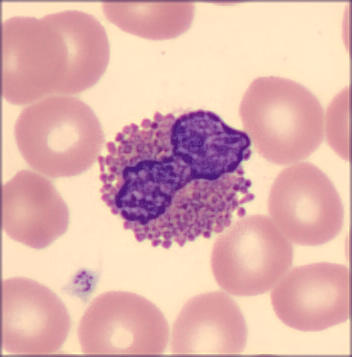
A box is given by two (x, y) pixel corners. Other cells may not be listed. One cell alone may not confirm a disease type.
Blood smear, cell morphology.
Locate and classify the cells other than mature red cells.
Eosinophil: (98, 103)-(254, 249)